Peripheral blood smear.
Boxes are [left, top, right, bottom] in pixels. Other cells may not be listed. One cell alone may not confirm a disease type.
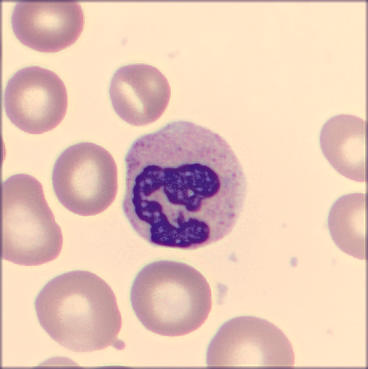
Neutrophil: [121, 121, 246, 251]